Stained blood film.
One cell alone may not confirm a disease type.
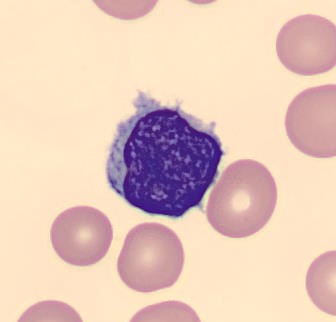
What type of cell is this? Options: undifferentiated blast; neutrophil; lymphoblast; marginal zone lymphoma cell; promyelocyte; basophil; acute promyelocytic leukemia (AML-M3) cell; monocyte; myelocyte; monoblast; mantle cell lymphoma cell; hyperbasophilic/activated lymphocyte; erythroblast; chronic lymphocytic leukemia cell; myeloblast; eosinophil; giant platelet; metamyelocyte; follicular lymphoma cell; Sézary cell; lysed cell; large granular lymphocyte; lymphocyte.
Lymphocyte.